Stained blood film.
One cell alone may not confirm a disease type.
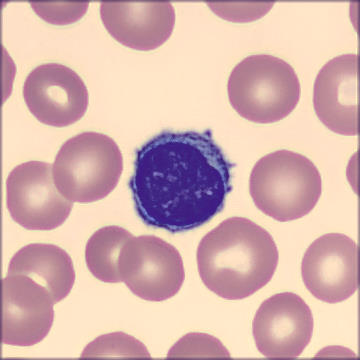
Cell type: chronic lymphocytic leukemia cell.